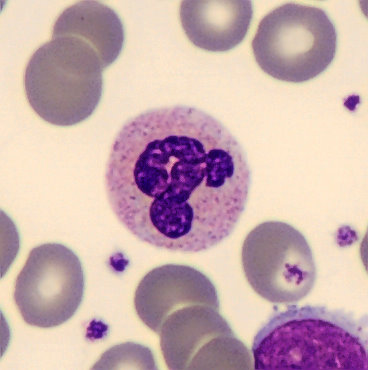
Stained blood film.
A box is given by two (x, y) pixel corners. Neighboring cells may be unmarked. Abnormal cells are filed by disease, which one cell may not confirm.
Neutrophil: (102, 103)-(252, 254)